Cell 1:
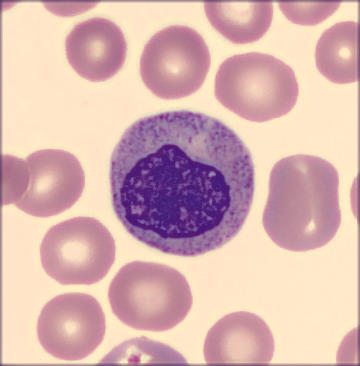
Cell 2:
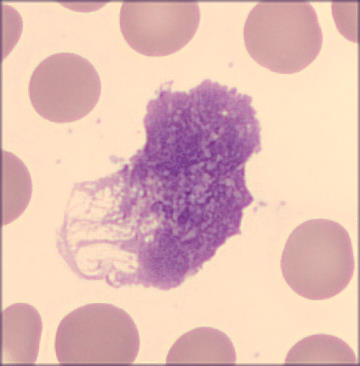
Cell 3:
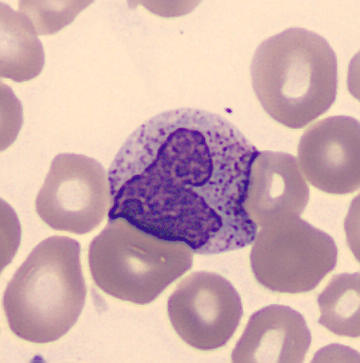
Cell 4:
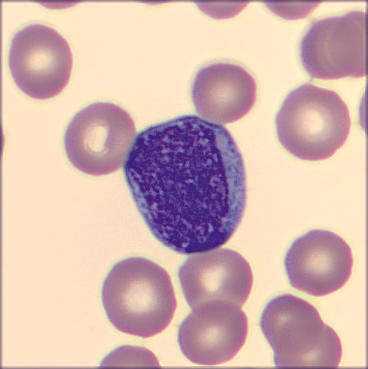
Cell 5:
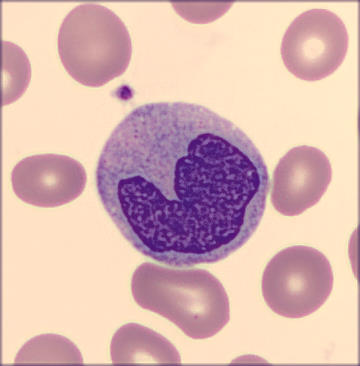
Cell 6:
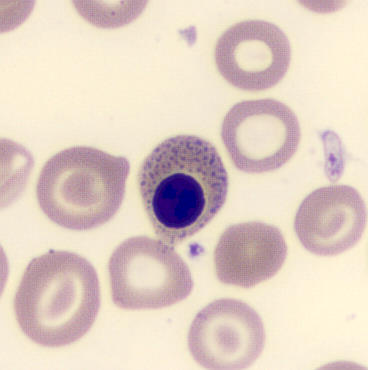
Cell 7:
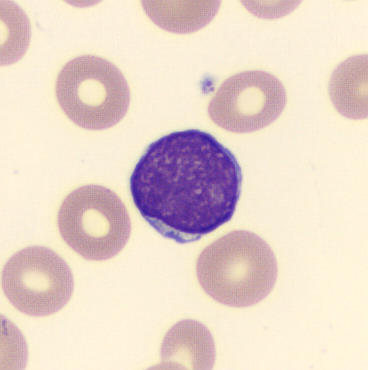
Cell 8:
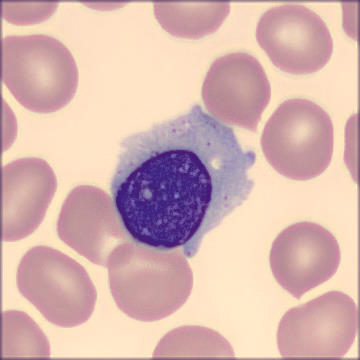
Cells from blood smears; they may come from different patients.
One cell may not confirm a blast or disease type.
Cell 1: myelocyte
Cell 2: lysed cell
Cell 3: metamyelocyte
Cell 4: lymphoblast
Cell 5: monocyte
Cell 6: erythroblast
Cell 7: lymphocyte
Cell 8: large granular lymphocyte